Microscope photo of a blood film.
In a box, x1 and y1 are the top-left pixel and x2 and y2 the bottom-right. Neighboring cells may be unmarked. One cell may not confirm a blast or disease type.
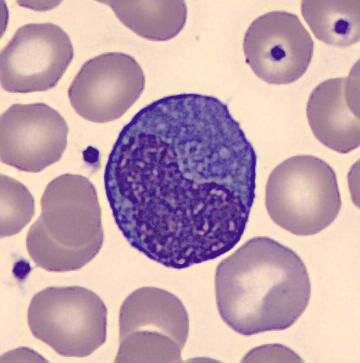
x1=99 y1=90 x2=256 y2=271: hyperbasophilic/activated lymphocyte